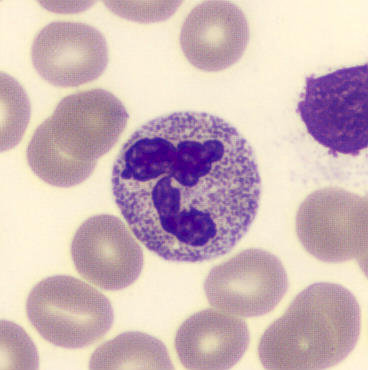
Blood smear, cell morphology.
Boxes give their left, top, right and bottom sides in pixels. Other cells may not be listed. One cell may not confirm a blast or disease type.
left=109, top=107, right=265, bottom=266: neutrophil